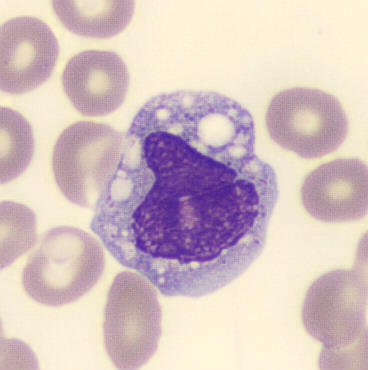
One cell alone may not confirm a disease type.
Blood smear, cell morphology.
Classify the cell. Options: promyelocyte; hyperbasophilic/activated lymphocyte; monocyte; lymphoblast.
Monocyte.